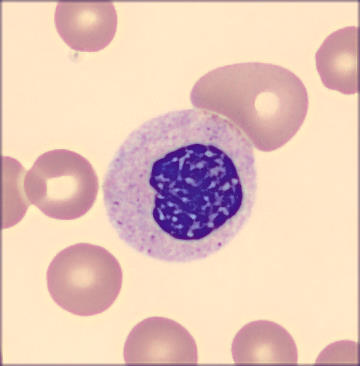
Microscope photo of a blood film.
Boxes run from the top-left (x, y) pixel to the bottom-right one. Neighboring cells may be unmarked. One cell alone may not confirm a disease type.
(101, 107) to (257, 265): neutrophil